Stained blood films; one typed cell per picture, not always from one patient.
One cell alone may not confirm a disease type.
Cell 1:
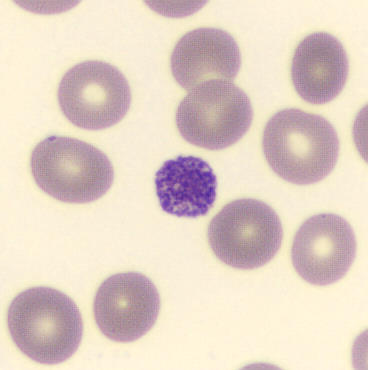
Giant platelet.
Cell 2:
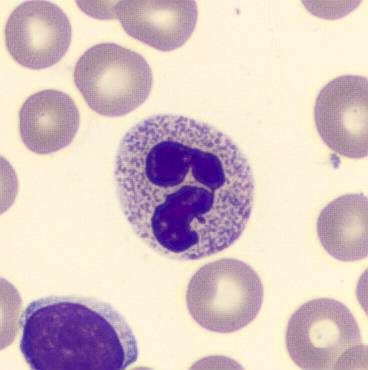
Neutrophil.
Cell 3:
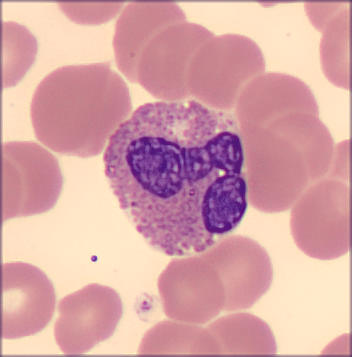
Eosinophil.
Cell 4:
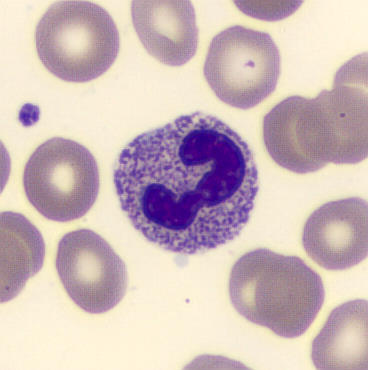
Neutrophil.